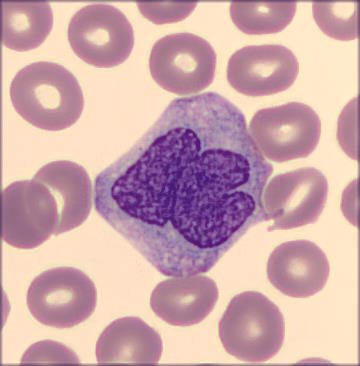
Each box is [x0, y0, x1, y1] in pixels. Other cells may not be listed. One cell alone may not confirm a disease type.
Stained blood film.
[92, 92, 272, 278]: monocyte